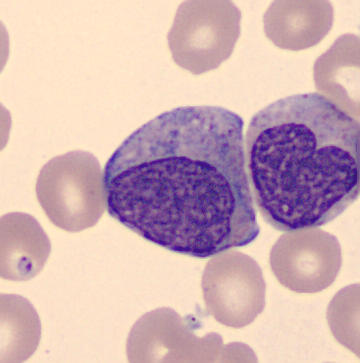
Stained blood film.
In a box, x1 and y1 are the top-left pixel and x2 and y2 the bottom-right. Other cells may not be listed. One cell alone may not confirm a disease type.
Myelocyte: x1=99 y1=104 x2=257 y2=260